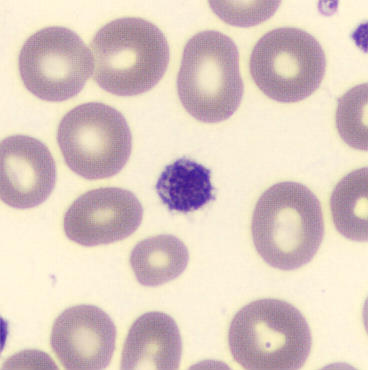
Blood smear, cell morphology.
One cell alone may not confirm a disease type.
This is a giant platelet.